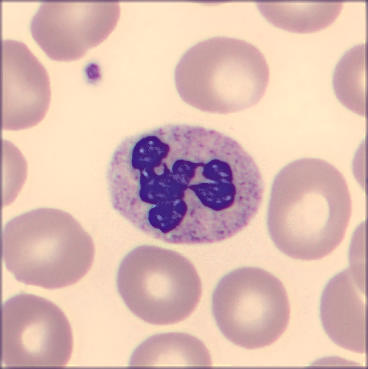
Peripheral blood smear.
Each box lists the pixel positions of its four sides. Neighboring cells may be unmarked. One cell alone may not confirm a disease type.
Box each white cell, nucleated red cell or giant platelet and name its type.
Neutrophil: left=106, top=121, right=262, bottom=245